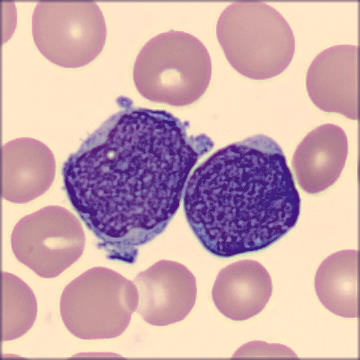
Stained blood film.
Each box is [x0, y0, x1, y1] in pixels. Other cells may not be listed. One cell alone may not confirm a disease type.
Undifferentiated blast: [60, 105, 200, 263]
Undifferentiated blast: [183, 133, 302, 258]